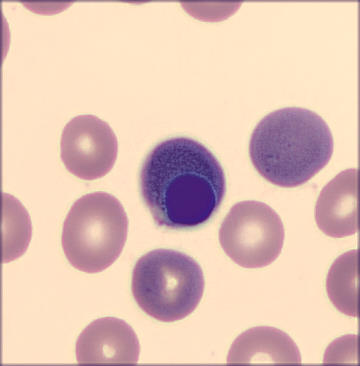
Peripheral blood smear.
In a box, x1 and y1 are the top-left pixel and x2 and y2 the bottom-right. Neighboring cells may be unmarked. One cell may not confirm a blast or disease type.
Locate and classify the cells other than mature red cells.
Erythroblast: x1=138 y1=134 x2=226 y2=230